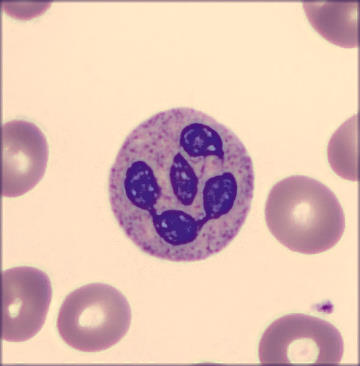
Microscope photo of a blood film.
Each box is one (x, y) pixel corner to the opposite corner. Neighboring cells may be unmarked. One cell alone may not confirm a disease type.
Neutrophil: (107, 105) to (255, 264)